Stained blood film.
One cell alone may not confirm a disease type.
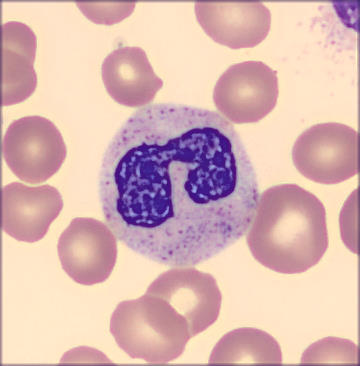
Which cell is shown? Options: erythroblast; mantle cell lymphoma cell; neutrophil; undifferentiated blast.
Neutrophil.